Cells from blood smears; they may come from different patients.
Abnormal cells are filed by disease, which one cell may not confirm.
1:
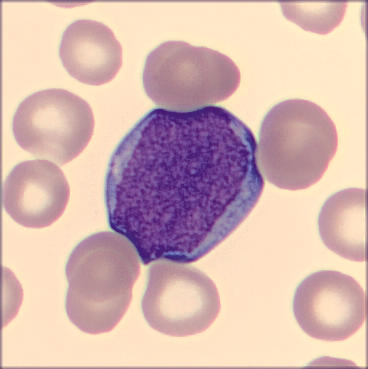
Promyelocyte.
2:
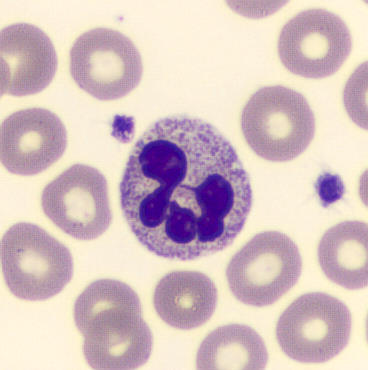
Neutrophil.
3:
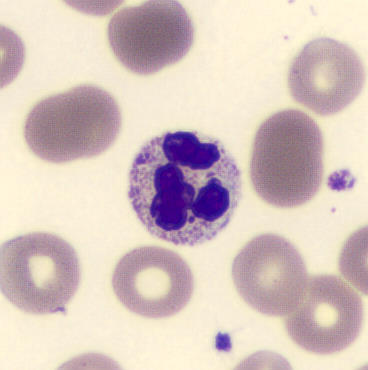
Neutrophil.
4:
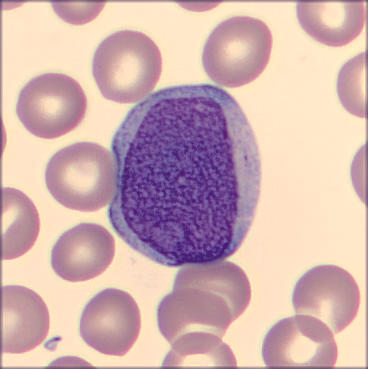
Monoblast.
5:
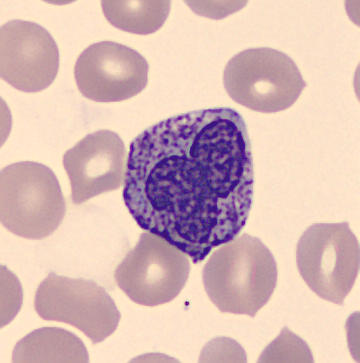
Metamyelocyte.
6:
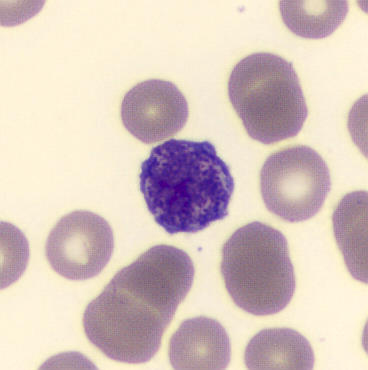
Giant platelet.